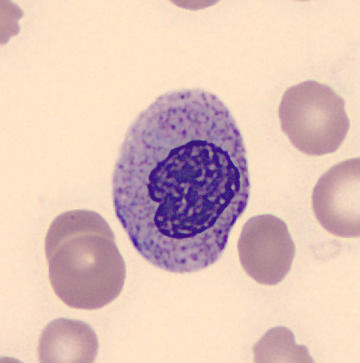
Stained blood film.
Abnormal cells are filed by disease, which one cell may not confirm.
Metamyelocyte.